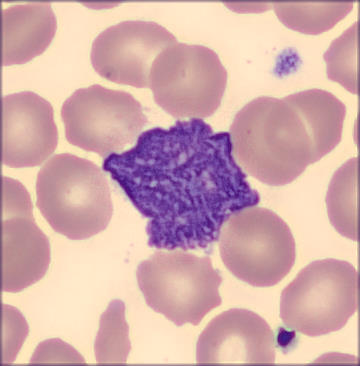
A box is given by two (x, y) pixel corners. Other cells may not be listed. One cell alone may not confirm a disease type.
Peripheral blood smear.
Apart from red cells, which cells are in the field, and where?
Lysed cell: (100, 117)-(256, 254)